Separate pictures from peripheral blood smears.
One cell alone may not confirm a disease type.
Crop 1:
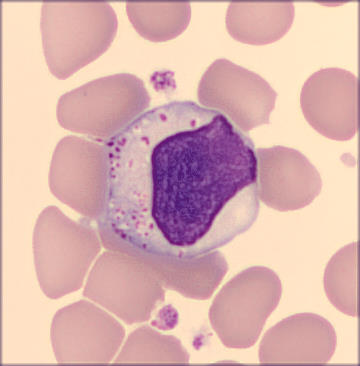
Large granular lymphocyte.
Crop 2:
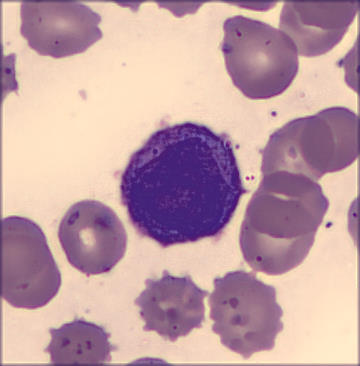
Acute promyelocytic leukemia (AML-M3) cell.
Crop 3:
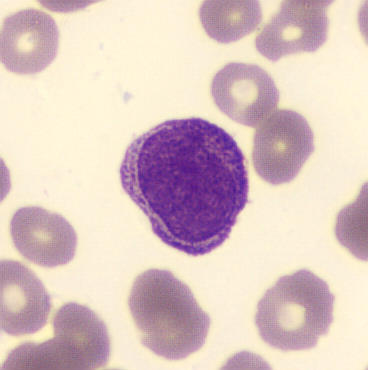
Acute promyelocytic leukemia (AML-M3) cell.
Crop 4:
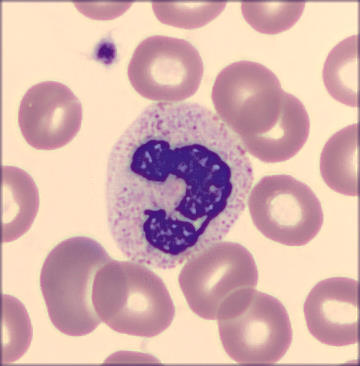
Neutrophil.
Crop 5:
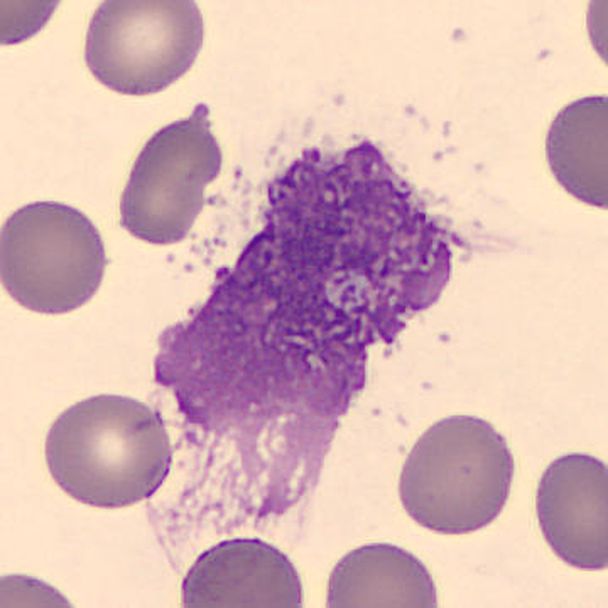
Lysed cell.
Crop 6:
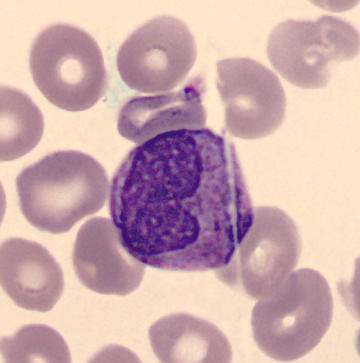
Metamyelocyte.